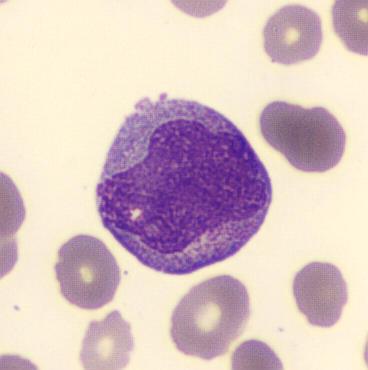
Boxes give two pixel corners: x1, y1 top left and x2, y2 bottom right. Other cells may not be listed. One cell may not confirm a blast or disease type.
Blood smear, cell morphology.
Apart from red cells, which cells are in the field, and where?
Acute promyelocytic leukemia (AML-M3) cell: x1=94 y1=93 x2=272 y2=278